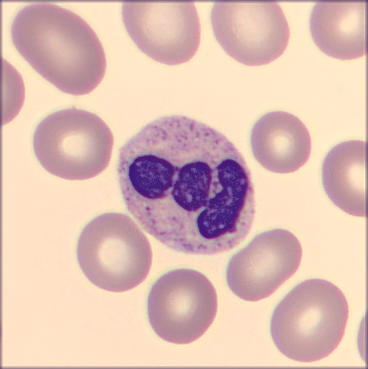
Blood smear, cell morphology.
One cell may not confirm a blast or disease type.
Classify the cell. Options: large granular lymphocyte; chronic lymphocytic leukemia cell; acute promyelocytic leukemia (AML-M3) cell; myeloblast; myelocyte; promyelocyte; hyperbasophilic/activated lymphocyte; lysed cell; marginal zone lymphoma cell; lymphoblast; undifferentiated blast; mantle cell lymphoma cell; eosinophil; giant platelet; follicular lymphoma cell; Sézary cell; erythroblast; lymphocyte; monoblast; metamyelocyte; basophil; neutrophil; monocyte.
Neutrophil.